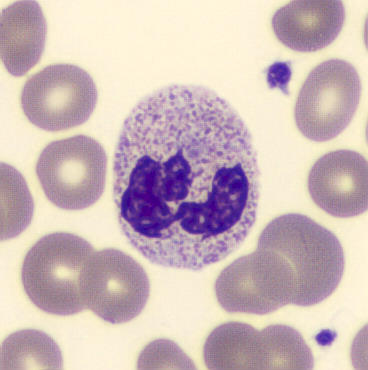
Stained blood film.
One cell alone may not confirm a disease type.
Classified as a neutrophil.